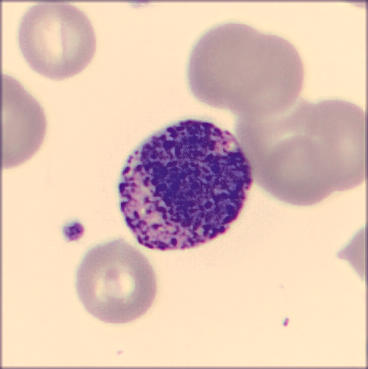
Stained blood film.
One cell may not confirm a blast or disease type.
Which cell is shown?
The cell is a basophil.